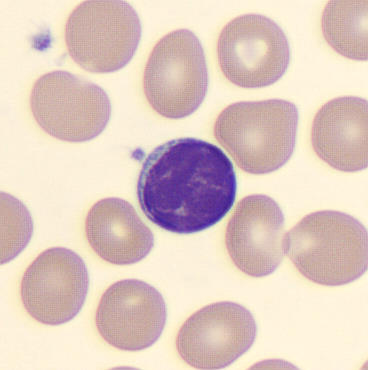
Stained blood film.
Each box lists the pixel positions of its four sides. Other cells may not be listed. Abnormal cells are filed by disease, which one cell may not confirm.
left=135, top=134, right=238, bottom=236: chronic lymphocytic leukemia cell